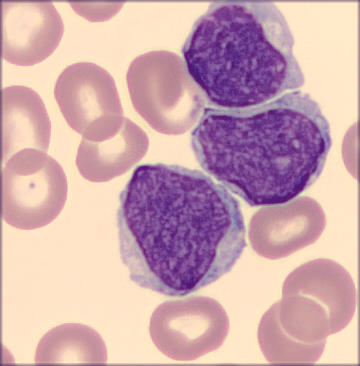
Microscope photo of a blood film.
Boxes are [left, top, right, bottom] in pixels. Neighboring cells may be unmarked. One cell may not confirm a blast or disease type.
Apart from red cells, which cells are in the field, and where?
3 cells are marked: chronic lymphocytic leukemia cell (3).
Chronic lymphocytic leukemia cell: [115, 161, 244, 296]
Chronic lymphocytic leukemia cell: [181, 2, 303, 111]
Chronic lymphocytic leukemia cell: [190, 89, 331, 206]